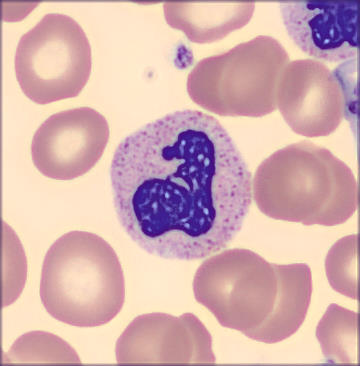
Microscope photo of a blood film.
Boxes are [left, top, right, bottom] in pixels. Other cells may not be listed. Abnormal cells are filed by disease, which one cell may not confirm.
[108, 108, 251, 262]: neutrophil